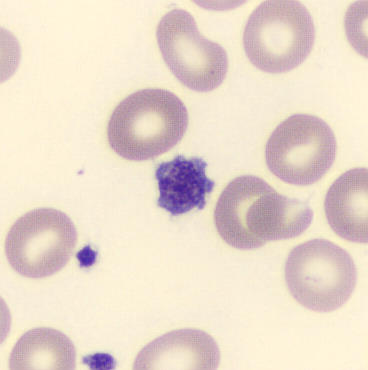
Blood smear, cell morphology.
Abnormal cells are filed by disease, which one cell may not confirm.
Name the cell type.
This is a giant platelet.